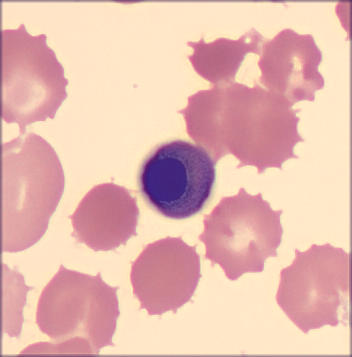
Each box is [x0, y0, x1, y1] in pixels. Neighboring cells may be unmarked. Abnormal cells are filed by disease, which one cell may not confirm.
Peripheral blood smear.
[137, 139, 217, 219]: erythroblast